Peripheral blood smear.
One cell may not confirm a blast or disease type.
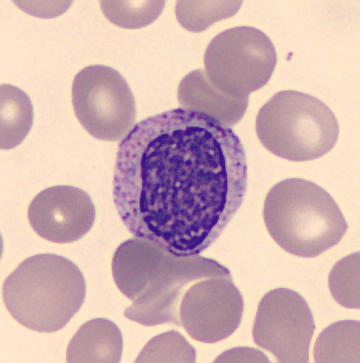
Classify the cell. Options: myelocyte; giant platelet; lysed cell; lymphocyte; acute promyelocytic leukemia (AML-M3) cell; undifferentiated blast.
The cell is a myelocyte.